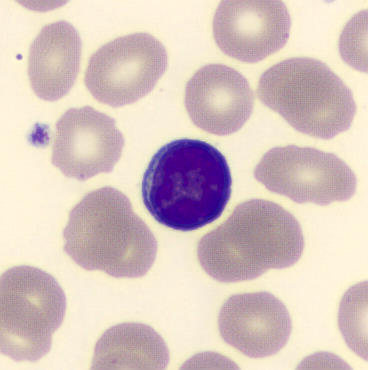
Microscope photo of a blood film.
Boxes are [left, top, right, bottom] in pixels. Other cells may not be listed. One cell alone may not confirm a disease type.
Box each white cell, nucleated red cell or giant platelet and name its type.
Chronic lymphocytic leukemia cell: [141, 134, 234, 231]